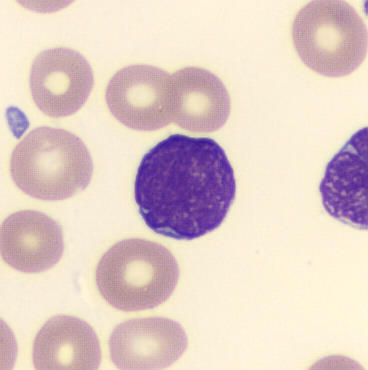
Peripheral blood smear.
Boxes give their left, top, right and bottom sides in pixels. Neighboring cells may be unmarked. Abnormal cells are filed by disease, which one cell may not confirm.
left=131, top=133, right=239, bottom=241: mantle cell lymphoma cell
left=317, top=118, right=368, bottom=232: mantle cell lymphoma cell